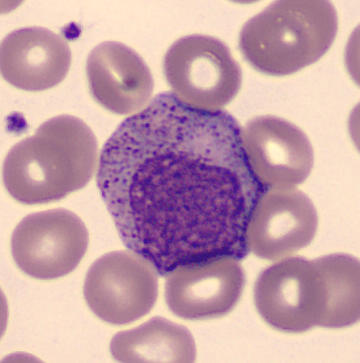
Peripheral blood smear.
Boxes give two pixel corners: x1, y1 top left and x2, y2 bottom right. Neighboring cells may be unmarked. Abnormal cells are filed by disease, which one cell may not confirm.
Promyelocyte: x1=94 y1=91 x2=269 y2=277